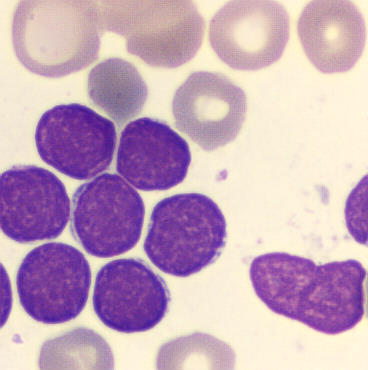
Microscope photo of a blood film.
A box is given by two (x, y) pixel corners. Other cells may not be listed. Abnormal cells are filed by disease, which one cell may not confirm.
Follicular lymphoma cell: (12, 238)-(89, 325)
Follicular lymphoma cell: (32, 101)-(117, 179)
Follicular lymphoma cell: (87, 252)-(181, 339)
Follicular lymphoma cell: (114, 116)-(192, 192)
Follicular lymphoma cell: (142, 190)-(229, 276)
5 cells are marked: follicular lymphoma cell (5).